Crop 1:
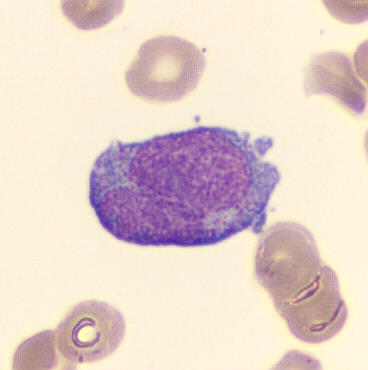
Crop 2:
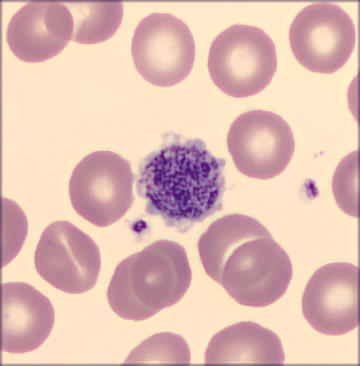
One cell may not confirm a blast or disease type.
Separate pictures from peripheral blood smears.
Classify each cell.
Crop 1: acute promyelocytic leukemia (AML-M3) cell
Crop 2: giant platelet